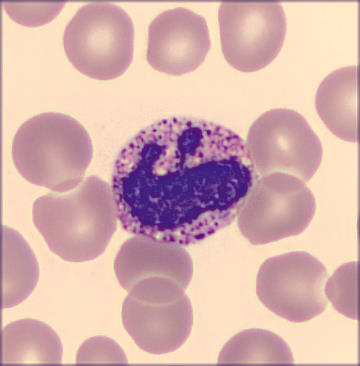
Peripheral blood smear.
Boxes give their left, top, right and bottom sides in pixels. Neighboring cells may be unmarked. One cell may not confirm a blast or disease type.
Basophil: left=109, top=113, right=253, bottom=247